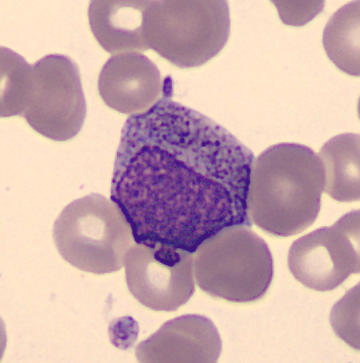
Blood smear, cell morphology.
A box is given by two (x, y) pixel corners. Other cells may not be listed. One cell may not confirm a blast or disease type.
(108, 98)-(253, 260): myelocyte